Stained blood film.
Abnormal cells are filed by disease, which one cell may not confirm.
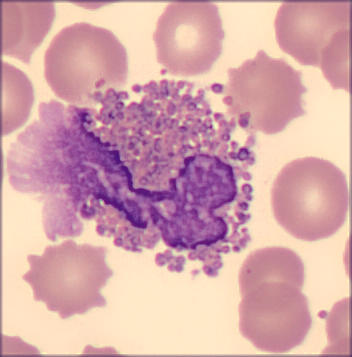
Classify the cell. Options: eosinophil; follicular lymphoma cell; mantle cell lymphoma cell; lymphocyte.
Eosinophil.